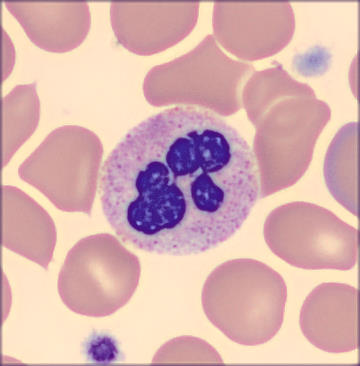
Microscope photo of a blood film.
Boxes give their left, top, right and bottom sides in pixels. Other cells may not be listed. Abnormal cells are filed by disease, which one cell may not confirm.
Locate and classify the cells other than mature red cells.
Neutrophil: left=99, top=104, right=257, bottom=258